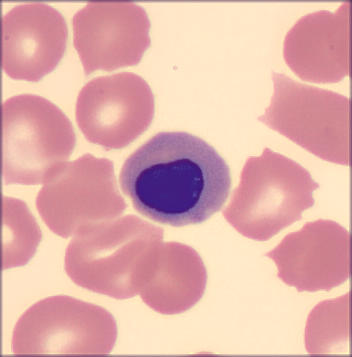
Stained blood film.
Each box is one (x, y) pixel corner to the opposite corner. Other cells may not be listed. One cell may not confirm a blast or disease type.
Erythroblast: (122, 130) to (230, 228)